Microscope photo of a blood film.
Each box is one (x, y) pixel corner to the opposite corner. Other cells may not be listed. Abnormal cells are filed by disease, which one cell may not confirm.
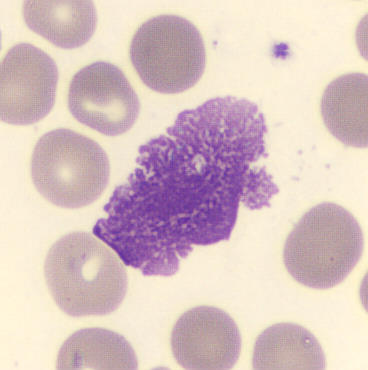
Lysed cell: (93, 99) to (268, 279)